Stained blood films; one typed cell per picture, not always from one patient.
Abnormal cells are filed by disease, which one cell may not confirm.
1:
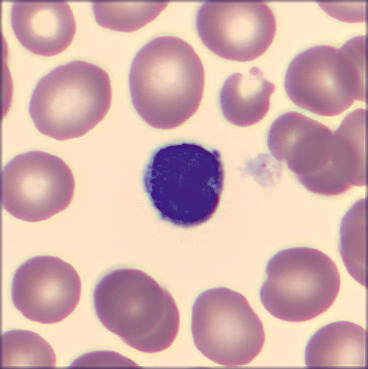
Lymphocyte.
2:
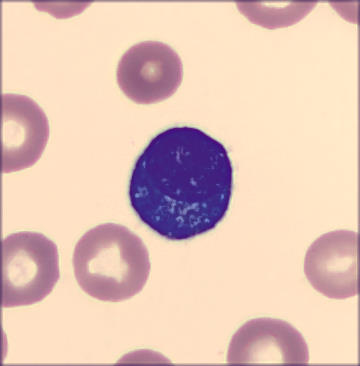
Hyperbasophilic/activated lymphocyte.